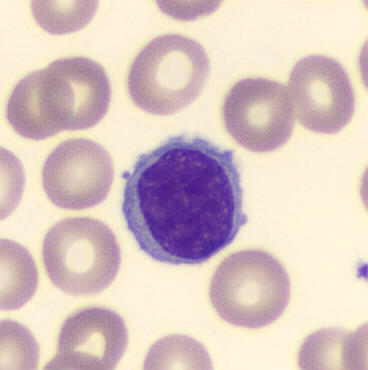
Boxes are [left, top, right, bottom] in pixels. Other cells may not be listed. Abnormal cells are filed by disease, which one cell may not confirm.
Stained blood film.
Marginal zone lymphoma cell: [119, 129, 247, 268]